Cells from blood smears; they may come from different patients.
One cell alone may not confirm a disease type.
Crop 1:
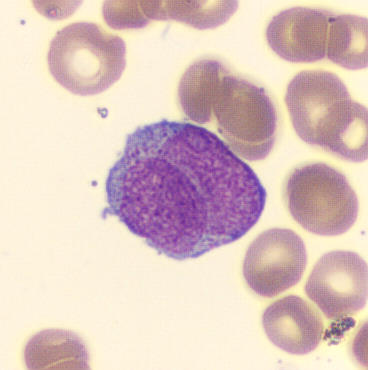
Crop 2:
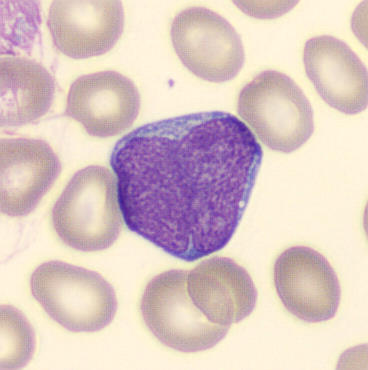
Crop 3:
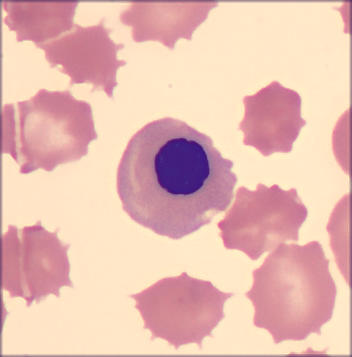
Crop 1: acute promyelocytic leukemia (AML-M3) cell
Crop 2: myeloblast
Crop 3: erythroblast